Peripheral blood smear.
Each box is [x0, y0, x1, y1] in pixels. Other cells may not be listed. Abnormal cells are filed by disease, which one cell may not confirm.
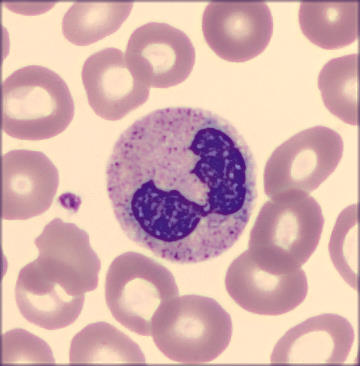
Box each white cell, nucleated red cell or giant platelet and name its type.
Neutrophil: [104, 105, 256, 265]